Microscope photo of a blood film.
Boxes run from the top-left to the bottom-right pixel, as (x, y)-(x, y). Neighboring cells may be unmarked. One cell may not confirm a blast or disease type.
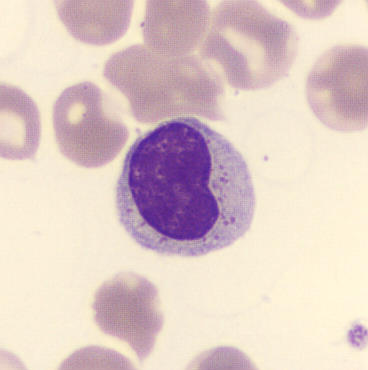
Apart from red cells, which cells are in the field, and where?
Large granular lymphocyte: (113, 117)-(258, 261)